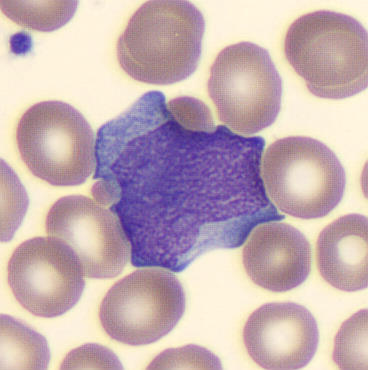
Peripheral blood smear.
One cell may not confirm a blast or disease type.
Cell type: undifferentiated blast.